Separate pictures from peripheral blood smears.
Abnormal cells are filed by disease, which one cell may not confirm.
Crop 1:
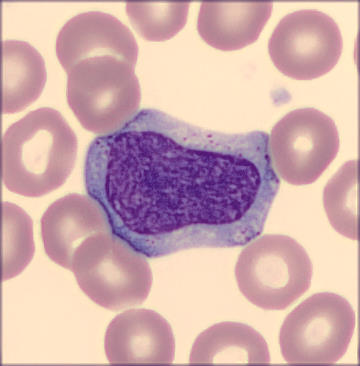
Hyperbasophilic/activated lymphocyte.
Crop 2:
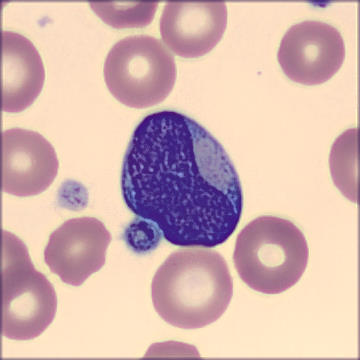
Myeloblast.
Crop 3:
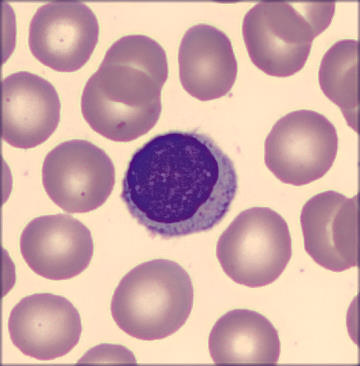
Large granular lymphocyte.
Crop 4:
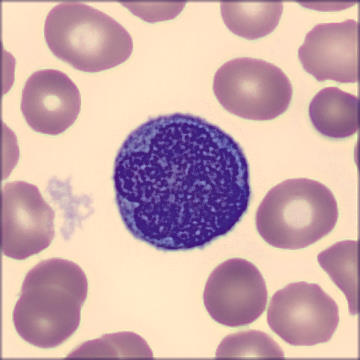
Acute promyelocytic leukemia (AML-M3) cell.